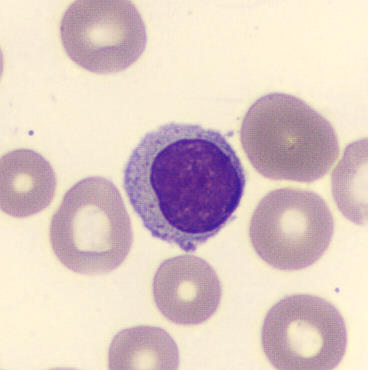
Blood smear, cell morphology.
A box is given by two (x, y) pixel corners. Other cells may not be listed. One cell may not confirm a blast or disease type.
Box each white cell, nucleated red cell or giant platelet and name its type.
Lymphocyte: (122, 120)-(247, 250)